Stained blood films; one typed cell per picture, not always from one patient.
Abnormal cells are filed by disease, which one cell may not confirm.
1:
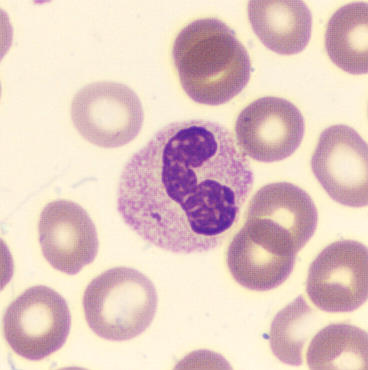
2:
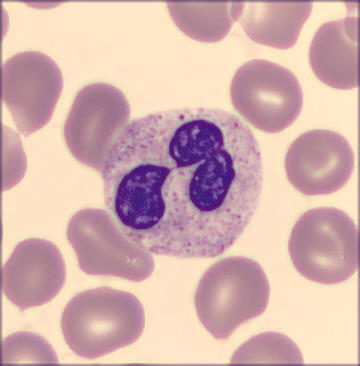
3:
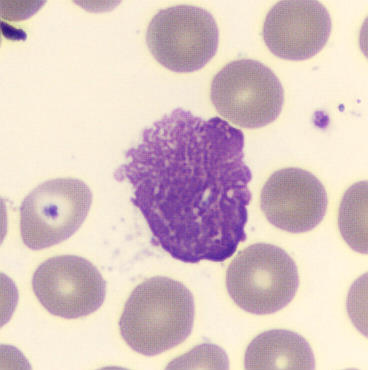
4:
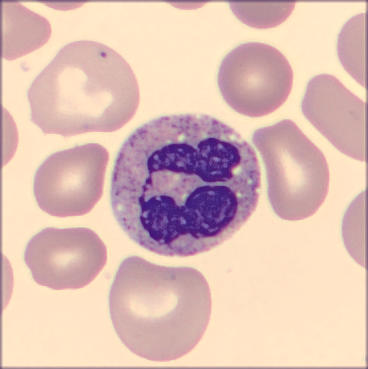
1: neutrophil
2: neutrophil
3: lysed cell
4: neutrophil